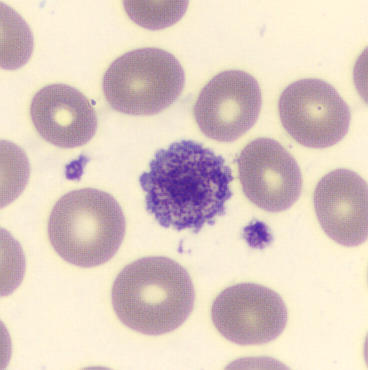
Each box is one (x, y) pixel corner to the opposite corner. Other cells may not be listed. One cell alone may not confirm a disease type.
Microscope photo of a blood film.
(138, 137) to (235, 235): giant platelet